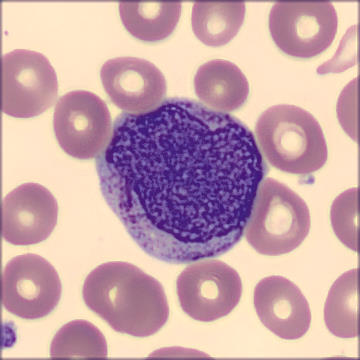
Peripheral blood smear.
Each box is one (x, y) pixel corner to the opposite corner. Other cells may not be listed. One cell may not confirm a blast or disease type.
Acute promyelocytic leukemia (AML-M3) cell: (94, 96) to (268, 264)